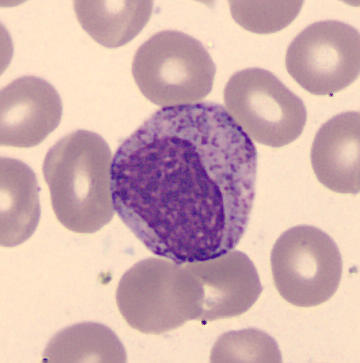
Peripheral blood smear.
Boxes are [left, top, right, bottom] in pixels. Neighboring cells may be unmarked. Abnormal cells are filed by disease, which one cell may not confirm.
Myelocyte: [108, 101, 259, 265]